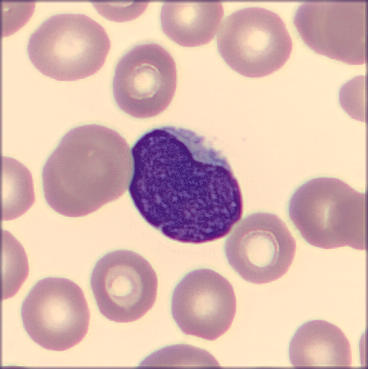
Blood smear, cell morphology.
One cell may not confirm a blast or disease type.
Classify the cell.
Lymphoblast.